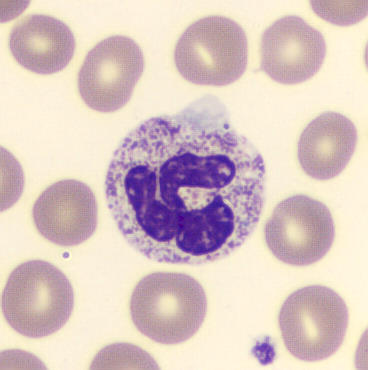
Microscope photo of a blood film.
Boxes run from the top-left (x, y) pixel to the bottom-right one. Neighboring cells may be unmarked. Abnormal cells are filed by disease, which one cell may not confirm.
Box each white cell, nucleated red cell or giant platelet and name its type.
Neutrophil: (102, 101) to (269, 269)